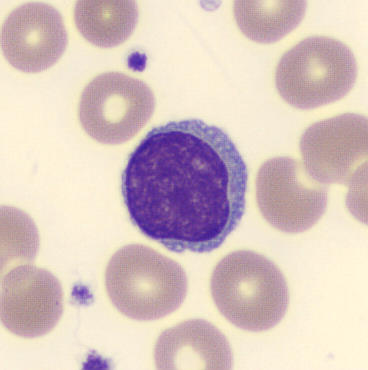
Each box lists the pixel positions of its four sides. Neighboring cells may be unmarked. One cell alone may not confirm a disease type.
Stained blood film.
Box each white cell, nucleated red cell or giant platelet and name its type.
Marginal zone lymphoma cell: left=119, top=117, right=251, bottom=256